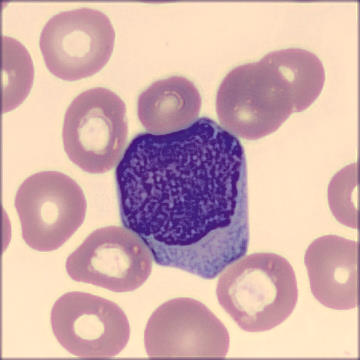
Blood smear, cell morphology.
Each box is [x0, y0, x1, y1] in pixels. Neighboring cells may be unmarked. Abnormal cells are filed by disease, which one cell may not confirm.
Undifferentiated blast: [114, 117, 252, 279]